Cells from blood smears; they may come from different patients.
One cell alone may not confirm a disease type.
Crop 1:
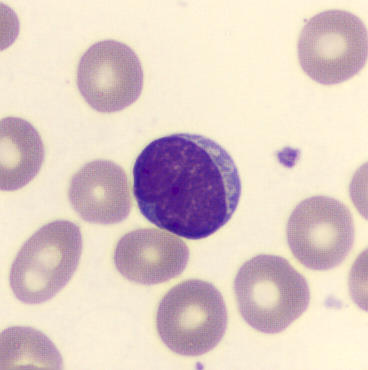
Lymphocyte.
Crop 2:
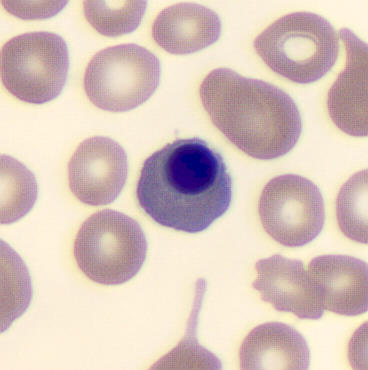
Erythroblast.
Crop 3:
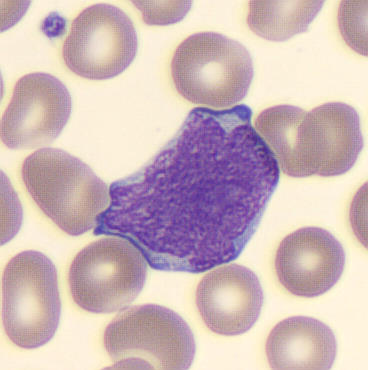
Myeloblast.